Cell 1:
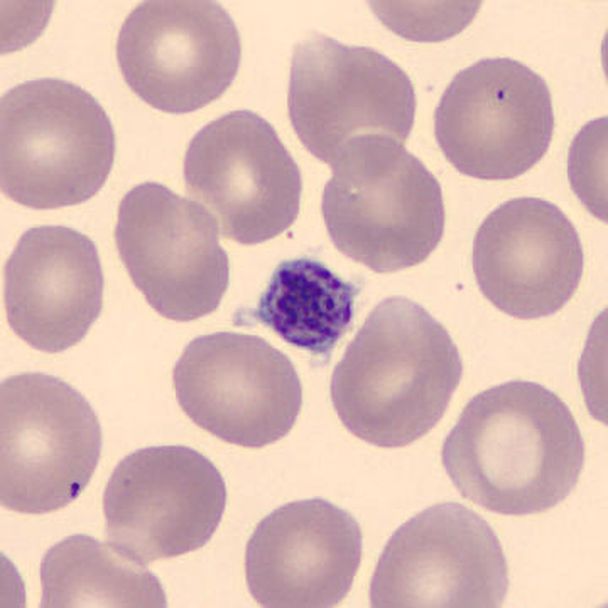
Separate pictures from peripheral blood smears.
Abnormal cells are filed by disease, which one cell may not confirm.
Giant platelet.
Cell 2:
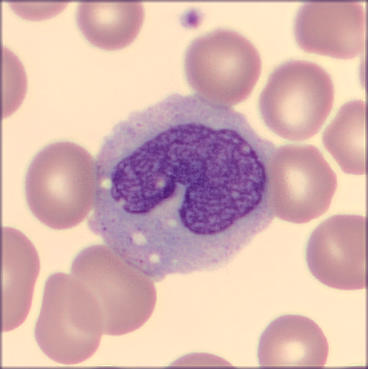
Monocyte.
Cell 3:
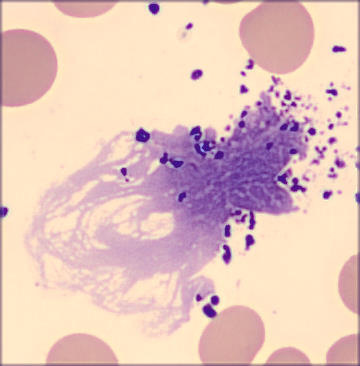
Lysed cell.